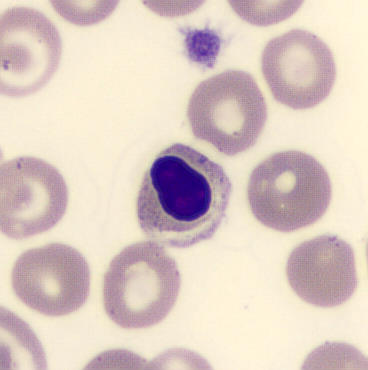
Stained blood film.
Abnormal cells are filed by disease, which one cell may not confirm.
The cell is an erythroblast.